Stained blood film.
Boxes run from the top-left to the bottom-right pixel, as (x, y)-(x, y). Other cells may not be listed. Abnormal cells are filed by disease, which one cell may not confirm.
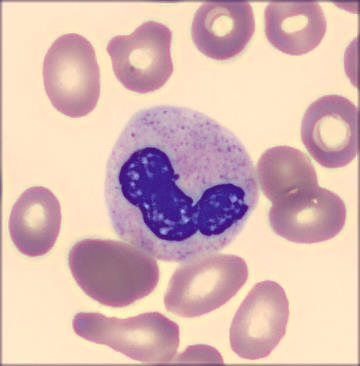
Neutrophil: (101, 104)-(258, 264)